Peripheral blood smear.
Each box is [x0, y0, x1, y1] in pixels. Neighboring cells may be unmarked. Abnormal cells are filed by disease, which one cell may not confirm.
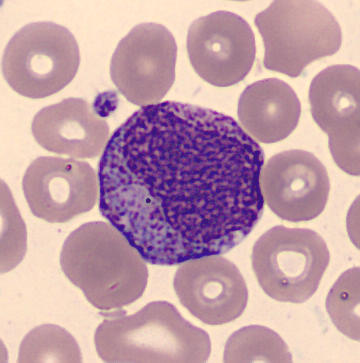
Promyelocyte: [93, 98, 267, 267]